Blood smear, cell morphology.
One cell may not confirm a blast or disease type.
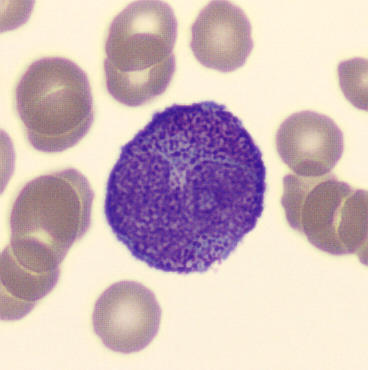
Promyelocyte.